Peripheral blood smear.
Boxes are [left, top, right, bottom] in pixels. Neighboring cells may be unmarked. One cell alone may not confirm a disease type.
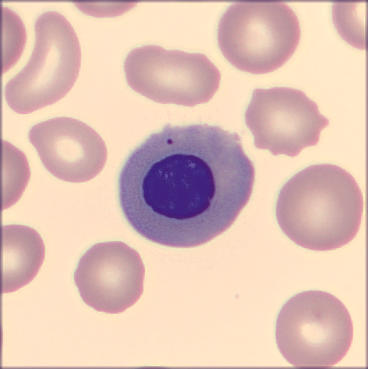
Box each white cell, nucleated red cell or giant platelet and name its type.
Erythroblast: [116, 122, 255, 250]